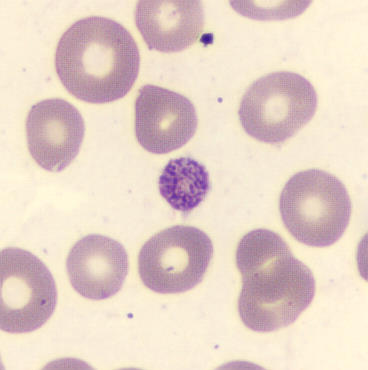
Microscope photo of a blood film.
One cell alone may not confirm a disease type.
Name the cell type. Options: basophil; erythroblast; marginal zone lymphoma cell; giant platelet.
The cell is a giant platelet.